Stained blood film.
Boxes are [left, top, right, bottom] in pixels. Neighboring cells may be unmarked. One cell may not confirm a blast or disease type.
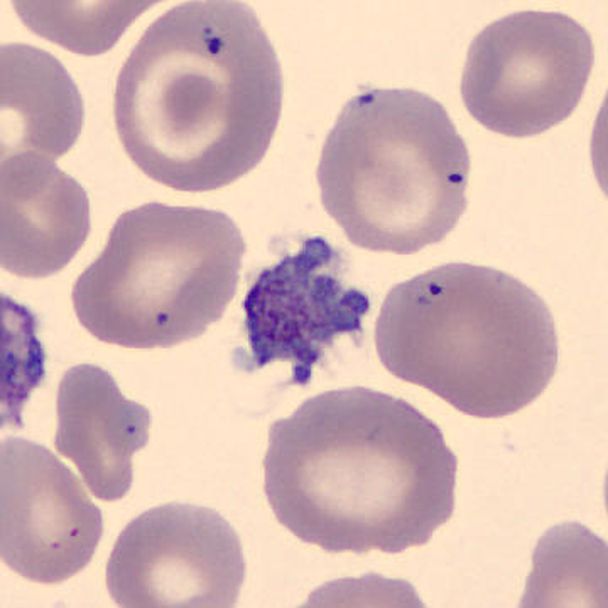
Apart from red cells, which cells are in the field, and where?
Giant platelet: [234, 231, 371, 394]